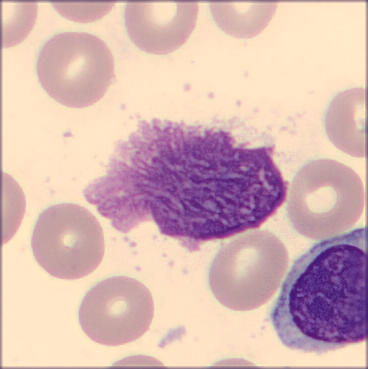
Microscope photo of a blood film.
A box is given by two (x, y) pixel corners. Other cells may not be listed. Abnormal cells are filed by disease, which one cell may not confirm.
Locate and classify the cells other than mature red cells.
Lysed cell: (85, 116)-(285, 248)
Marginal zone lymphoma cell: (260, 210)-(357, 365)